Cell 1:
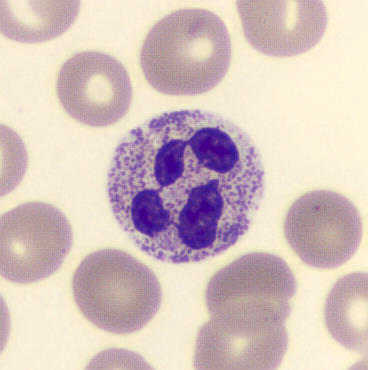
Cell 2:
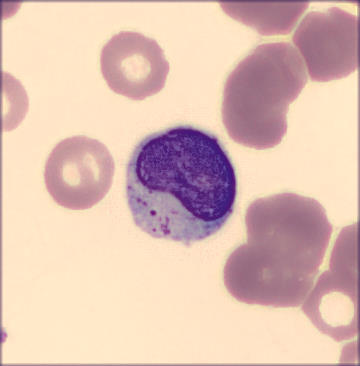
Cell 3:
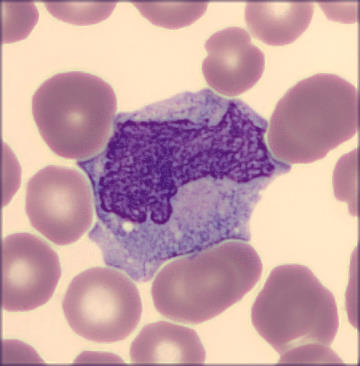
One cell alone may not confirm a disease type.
Stained blood films; one typed cell per picture, not always from one patient.
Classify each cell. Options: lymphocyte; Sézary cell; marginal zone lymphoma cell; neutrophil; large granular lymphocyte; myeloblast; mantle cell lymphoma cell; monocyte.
Cell 1: neutrophil
Cell 2: large granular lymphocyte
Cell 3: monocyte